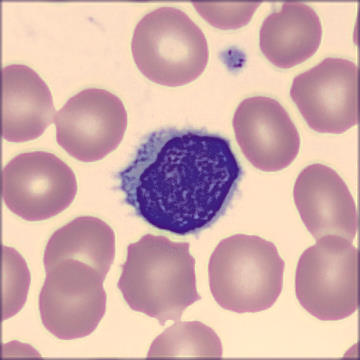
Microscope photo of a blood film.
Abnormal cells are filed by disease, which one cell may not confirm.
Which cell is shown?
This is a chronic lymphocytic leukemia cell.